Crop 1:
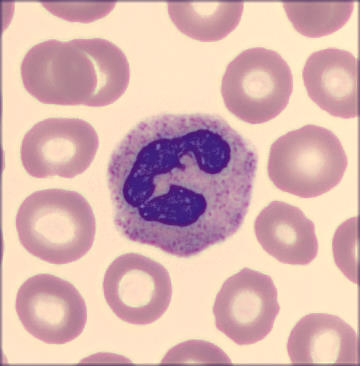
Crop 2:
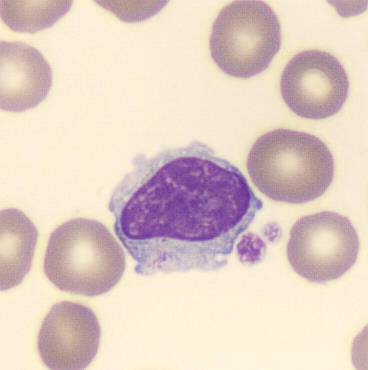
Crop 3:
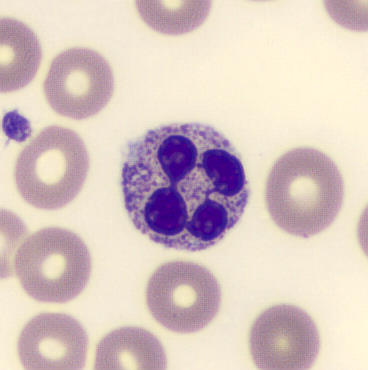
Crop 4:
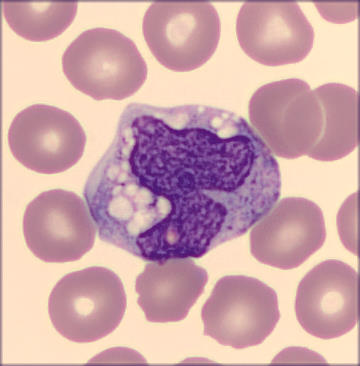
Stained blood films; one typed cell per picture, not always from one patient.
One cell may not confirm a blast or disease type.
Crop 1: neutrophil
Crop 2: large granular lymphocyte
Crop 3: neutrophil
Crop 4: monocyte